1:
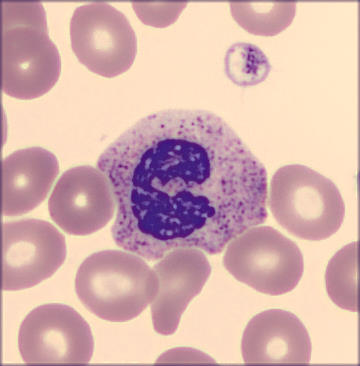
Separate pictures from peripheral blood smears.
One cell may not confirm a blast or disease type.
Neutrophil.
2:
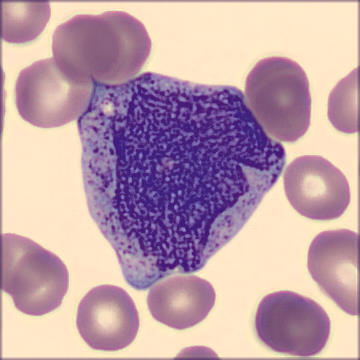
Acute promyelocytic leukemia (AML-M3) cell.
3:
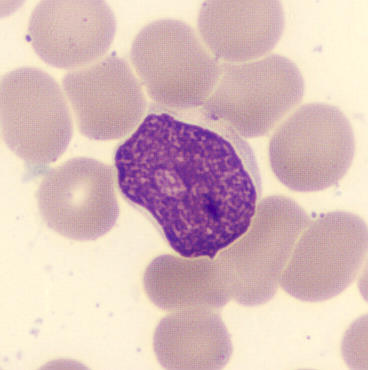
Myeloblast.
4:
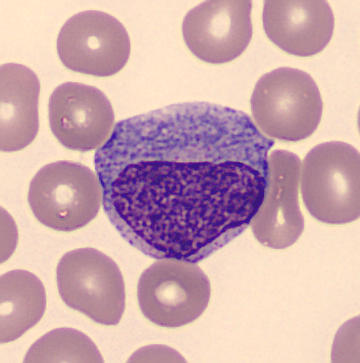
Monocyte.
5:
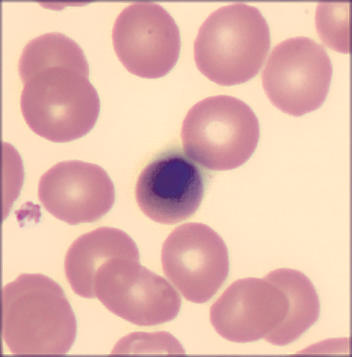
Erythroblast.
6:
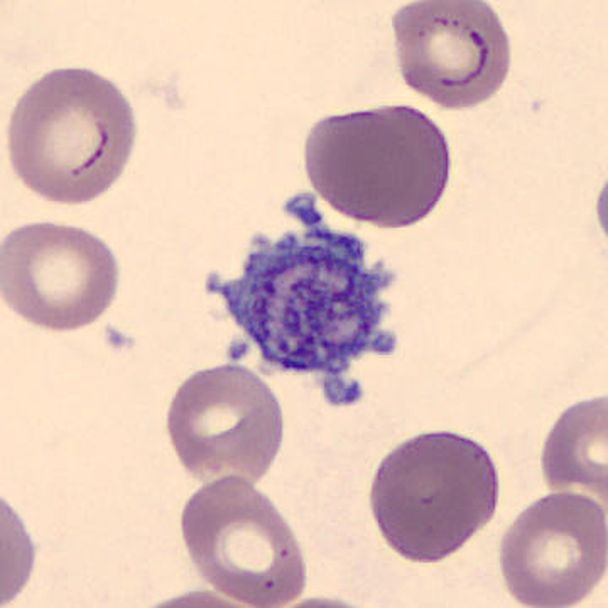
Giant platelet.